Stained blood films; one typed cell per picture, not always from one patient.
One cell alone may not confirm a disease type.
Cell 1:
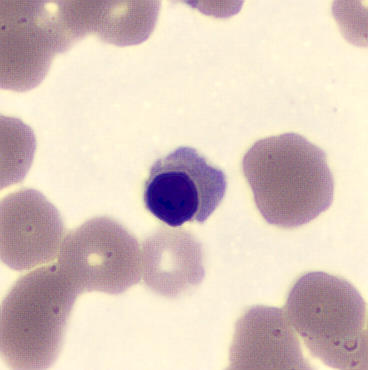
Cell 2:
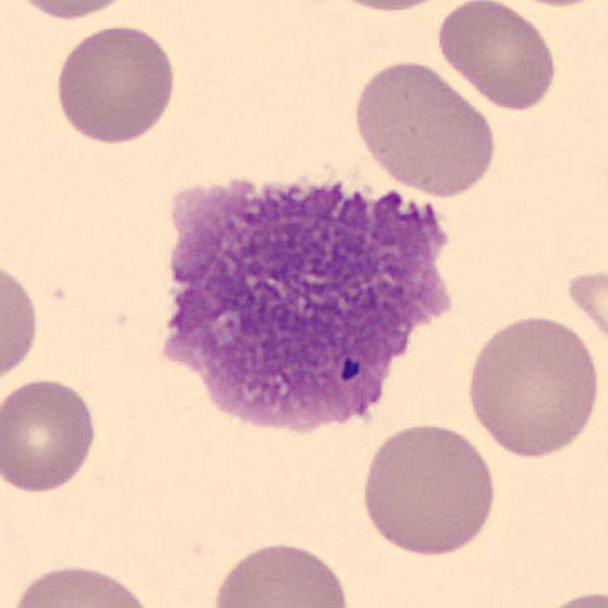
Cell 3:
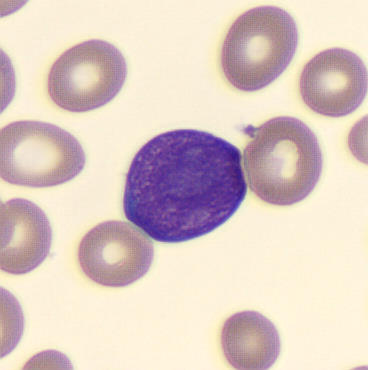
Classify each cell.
Cell 1: erythroblast
Cell 2: lysed cell
Cell 3: lymphoblast